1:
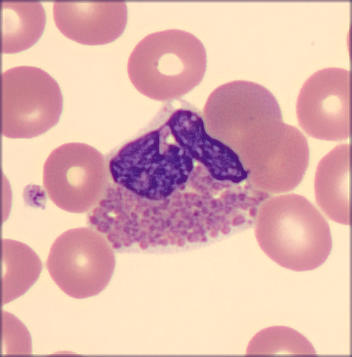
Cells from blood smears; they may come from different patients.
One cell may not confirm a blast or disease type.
Eosinophil.
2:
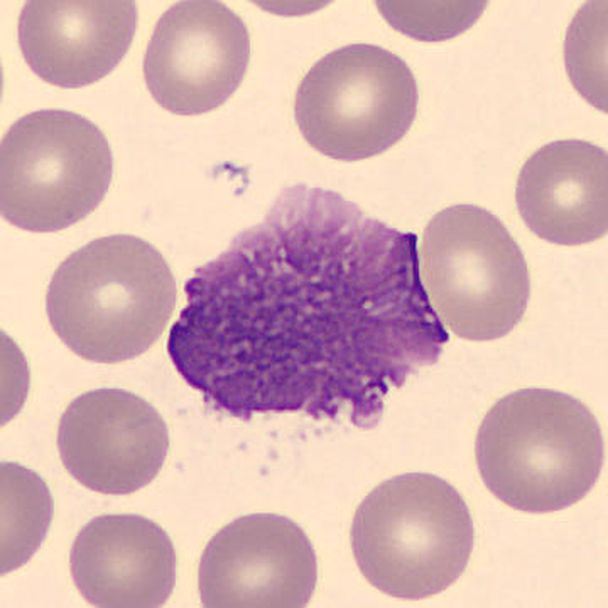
Lysed cell.
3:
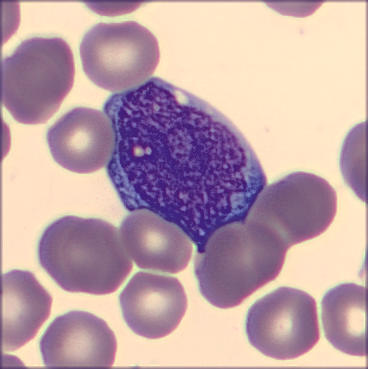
Lymphoblast.